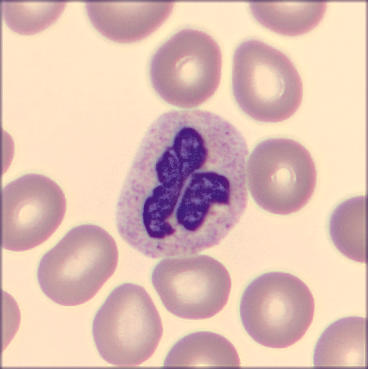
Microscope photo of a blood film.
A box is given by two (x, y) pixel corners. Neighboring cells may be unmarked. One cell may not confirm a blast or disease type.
Neutrophil: (114, 105)-(249, 261)